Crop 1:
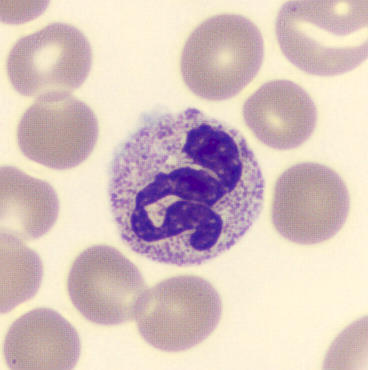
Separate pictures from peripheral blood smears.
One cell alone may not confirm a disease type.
Neutrophil.
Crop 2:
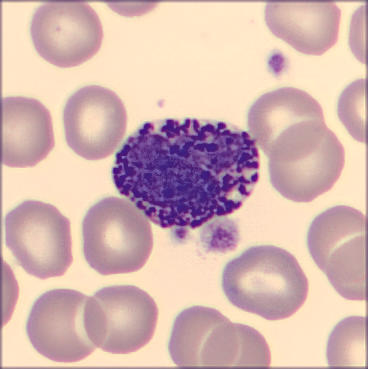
Basophil.
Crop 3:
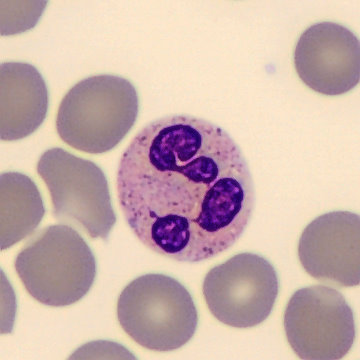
Neutrophil.